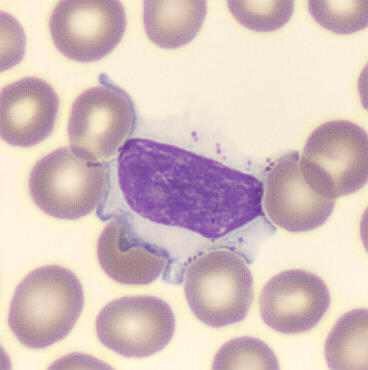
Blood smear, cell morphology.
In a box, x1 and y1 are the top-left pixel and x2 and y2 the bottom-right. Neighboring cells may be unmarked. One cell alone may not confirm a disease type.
x1=102 y1=132 x2=267 y2=285: large granular lymphocyte